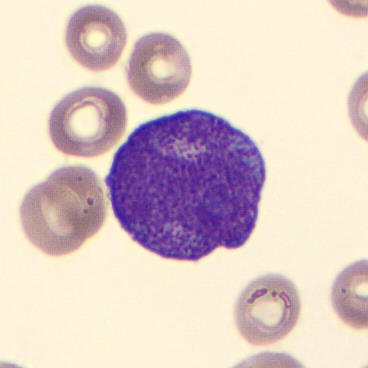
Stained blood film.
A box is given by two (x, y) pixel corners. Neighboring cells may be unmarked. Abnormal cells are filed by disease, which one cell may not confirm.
Acute promyelocytic leukemia (AML-M3) cell: (102, 105)-(273, 264)